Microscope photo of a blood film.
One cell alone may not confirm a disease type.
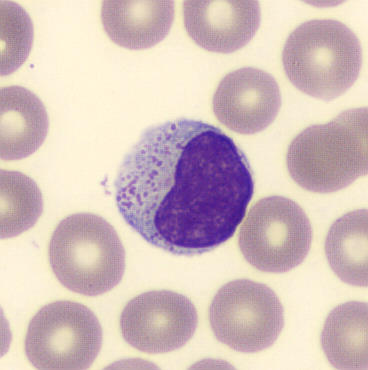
Cell type: large granular lymphocyte.